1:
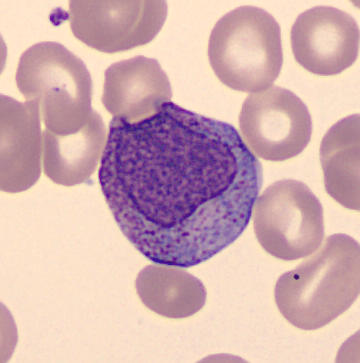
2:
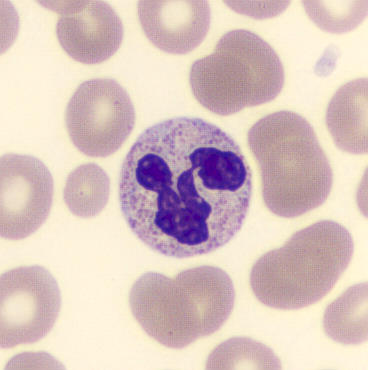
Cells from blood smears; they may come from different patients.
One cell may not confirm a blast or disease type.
1: large granular lymphocyte
2: neutrophil